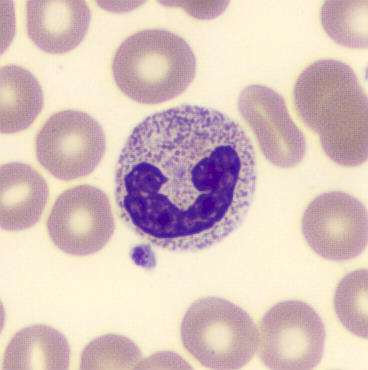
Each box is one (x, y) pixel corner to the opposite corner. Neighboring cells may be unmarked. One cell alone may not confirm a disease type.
Stained blood film.
(113, 101) to (259, 254): neutrophil